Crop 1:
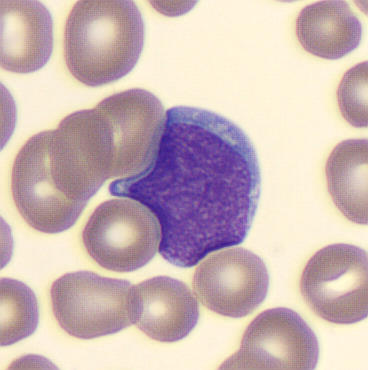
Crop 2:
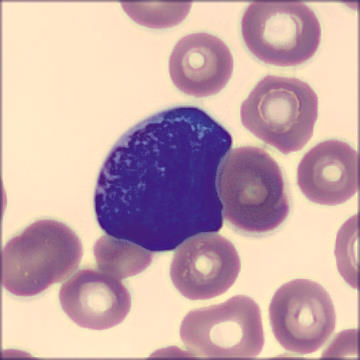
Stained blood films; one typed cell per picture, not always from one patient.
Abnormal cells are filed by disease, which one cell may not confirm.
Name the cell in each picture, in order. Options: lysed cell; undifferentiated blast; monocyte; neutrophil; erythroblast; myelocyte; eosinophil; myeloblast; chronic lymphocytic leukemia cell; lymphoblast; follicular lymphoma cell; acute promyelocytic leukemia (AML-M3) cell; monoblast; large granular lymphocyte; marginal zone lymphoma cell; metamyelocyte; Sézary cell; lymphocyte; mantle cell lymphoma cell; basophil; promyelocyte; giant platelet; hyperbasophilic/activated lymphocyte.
Crop 1: myeloblast
Crop 2: undifferentiated blast